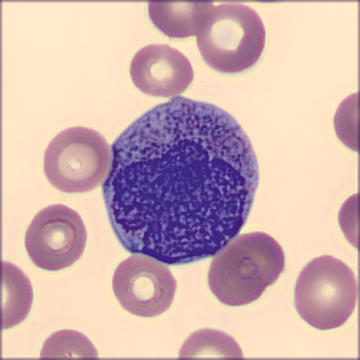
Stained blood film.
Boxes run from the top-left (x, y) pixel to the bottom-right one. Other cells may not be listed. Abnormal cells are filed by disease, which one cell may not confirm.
Acute promyelocytic leukemia (AML-M3) cell: (100, 96) to (261, 266)